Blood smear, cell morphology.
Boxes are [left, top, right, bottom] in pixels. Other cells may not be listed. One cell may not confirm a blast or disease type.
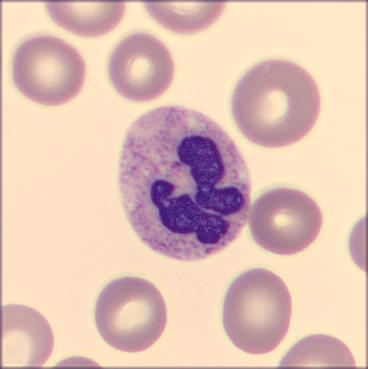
Neutrophil: [115, 104, 253, 260]